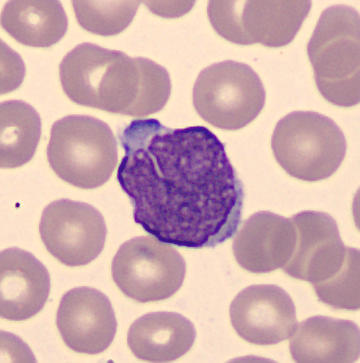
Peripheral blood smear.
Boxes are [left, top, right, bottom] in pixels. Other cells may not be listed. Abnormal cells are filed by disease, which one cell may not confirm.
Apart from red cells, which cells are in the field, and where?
Mantle cell lymphoma cell: [116, 119, 245, 251]